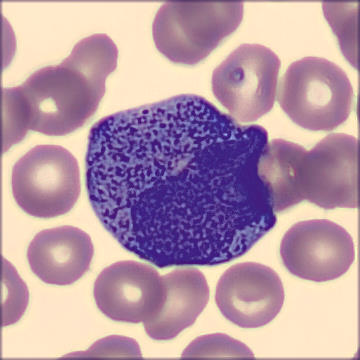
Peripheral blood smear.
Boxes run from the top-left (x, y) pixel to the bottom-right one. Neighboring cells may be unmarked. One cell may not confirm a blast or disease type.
Acute promyelocytic leukemia (AML-M3) cell: (81, 91) to (278, 270)